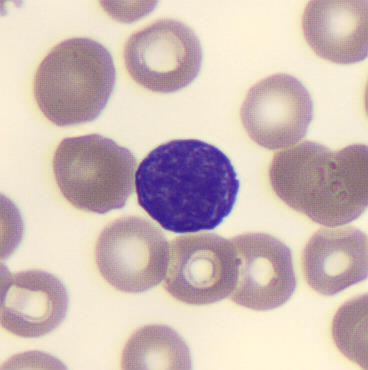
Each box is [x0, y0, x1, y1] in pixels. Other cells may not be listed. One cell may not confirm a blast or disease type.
Microscope photo of a blood film.
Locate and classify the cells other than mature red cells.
Lymphoblast: [133, 133, 242, 234]